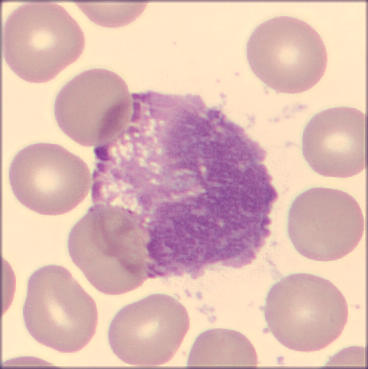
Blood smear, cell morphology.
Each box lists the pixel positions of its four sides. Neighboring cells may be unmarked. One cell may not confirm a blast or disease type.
Lysed cell: left=91, top=88, right=272, bottom=281